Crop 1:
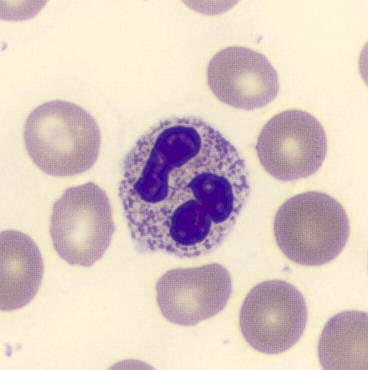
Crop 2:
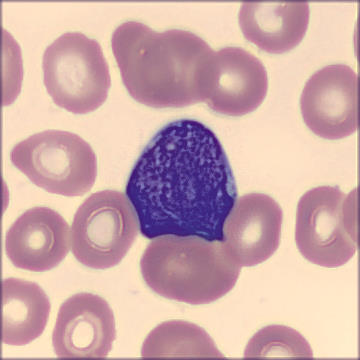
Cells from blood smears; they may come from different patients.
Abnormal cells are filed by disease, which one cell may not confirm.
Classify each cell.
Crop 1: neutrophil
Crop 2: undifferentiated blast